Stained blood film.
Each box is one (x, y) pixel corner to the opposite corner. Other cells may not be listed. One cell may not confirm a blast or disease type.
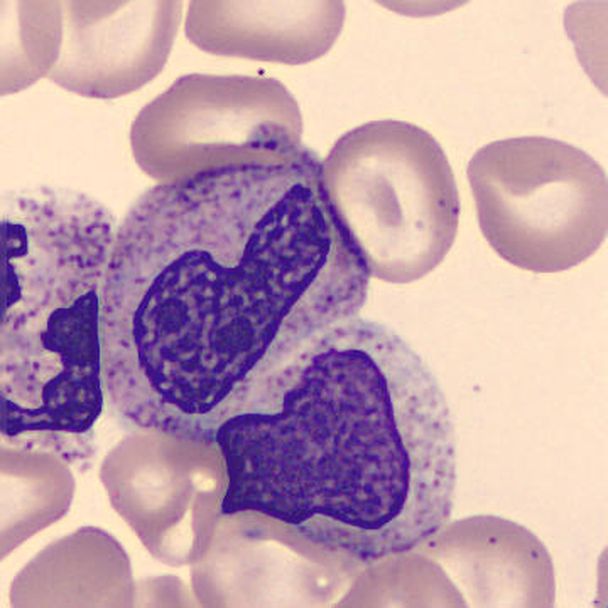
(101, 135) to (364, 509): metamyelocyte
(214, 316) to (458, 595): metamyelocyte